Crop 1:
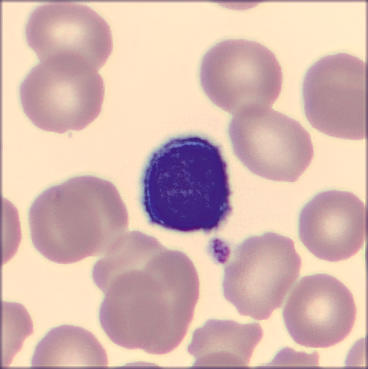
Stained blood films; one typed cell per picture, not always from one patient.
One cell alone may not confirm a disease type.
Lymphocyte.
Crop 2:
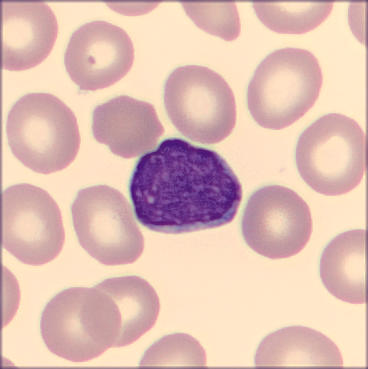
Lymphocyte.
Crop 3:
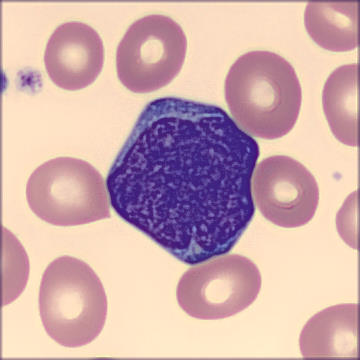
Undifferentiated blast.